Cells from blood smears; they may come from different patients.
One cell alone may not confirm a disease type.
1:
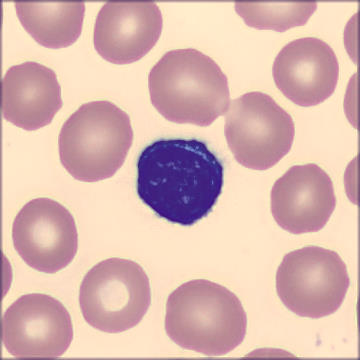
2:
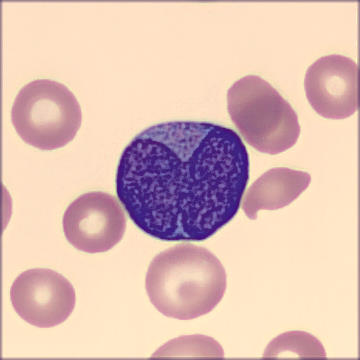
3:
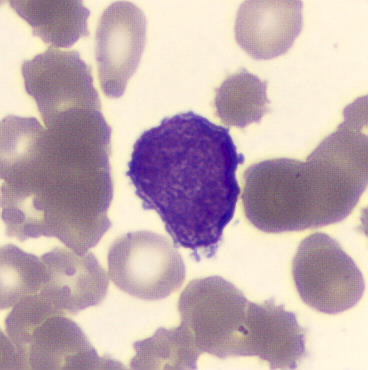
1: chronic lymphocytic leukemia cell
2: acute promyelocytic leukemia (AML-M3) cell
3: acute promyelocytic leukemia (AML-M3) cell